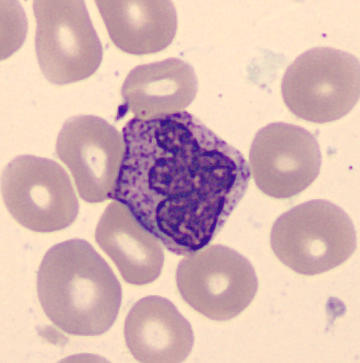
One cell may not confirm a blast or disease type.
Peripheral blood smear.
This is a metamyelocyte.